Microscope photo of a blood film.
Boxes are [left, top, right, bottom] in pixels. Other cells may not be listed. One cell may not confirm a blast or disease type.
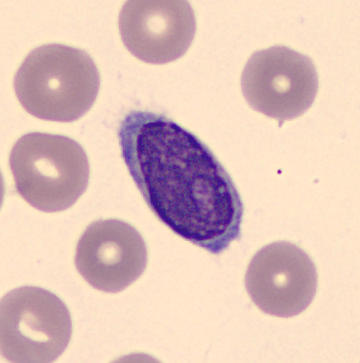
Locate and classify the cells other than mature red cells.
Chronic lymphocytic leukemia cell: [119, 107, 245, 254]